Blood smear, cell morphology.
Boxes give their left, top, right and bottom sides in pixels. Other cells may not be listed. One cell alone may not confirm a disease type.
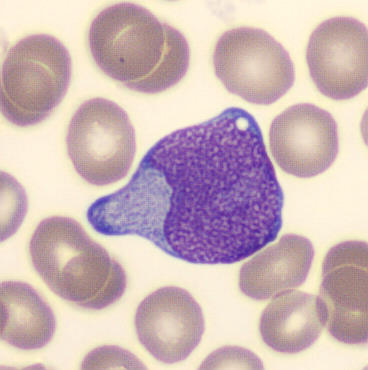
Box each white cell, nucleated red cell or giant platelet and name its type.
Myeloblast: left=83, top=105, right=289, bottom=269